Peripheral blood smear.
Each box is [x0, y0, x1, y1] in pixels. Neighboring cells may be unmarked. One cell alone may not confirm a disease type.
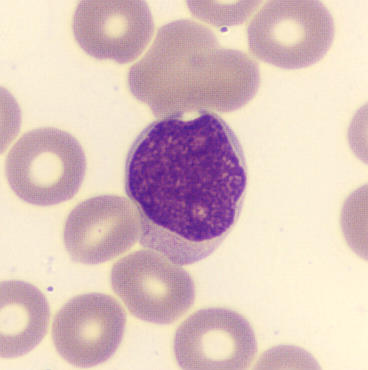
Myeloblast: [122, 108, 251, 266]